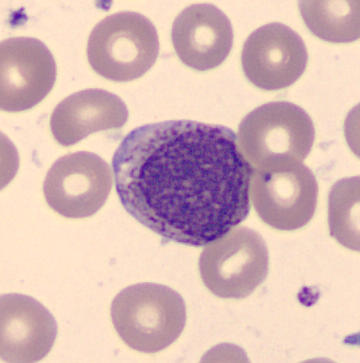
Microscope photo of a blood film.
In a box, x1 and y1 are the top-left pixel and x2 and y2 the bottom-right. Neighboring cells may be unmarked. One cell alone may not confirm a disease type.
Myelocyte: x1=111 y1=117 x2=253 y2=247